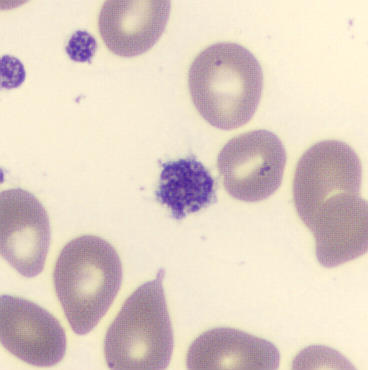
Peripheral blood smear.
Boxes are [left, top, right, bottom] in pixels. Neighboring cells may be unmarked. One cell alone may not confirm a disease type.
Giant platelet: [152, 155, 217, 221]